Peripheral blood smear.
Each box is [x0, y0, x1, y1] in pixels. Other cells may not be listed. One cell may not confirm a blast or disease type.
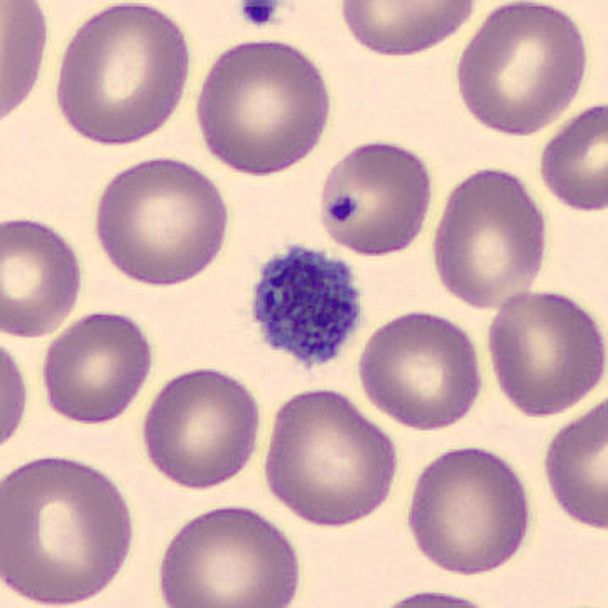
Giant platelet: [251, 247, 363, 362]